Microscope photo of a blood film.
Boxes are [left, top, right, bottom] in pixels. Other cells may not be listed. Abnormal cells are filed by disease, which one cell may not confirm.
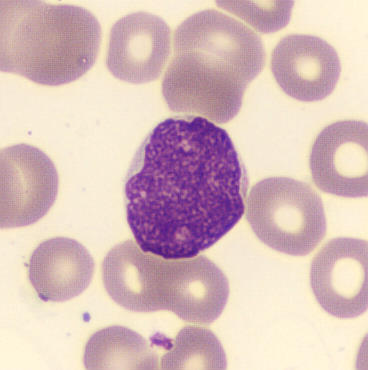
Myeloblast or undifferentiated blast (labeled differently on repeated readings): [122, 115, 251, 261]